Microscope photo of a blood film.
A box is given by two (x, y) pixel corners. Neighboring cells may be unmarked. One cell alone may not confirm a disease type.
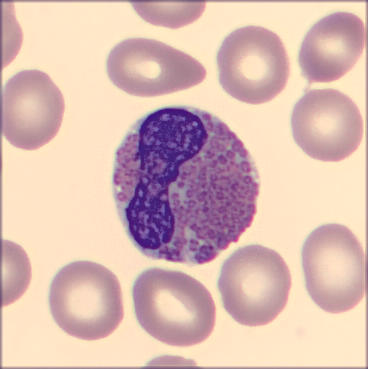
Eosinophil: (110, 105)-(260, 266)